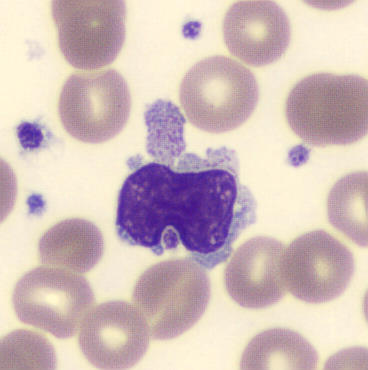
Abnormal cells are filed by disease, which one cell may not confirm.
Stained blood film.
Large granular lymphocyte.